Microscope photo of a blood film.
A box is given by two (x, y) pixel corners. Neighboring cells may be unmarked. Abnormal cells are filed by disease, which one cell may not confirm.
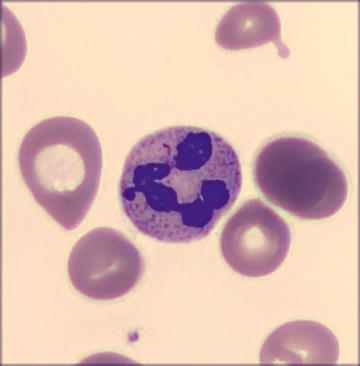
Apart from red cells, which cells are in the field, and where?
Neutrophil: (117, 124)-(242, 244)